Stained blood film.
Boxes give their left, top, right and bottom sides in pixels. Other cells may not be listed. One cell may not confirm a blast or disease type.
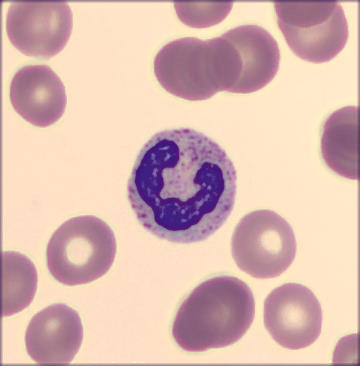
Neutrophil: left=126, top=125, right=238, bottom=246